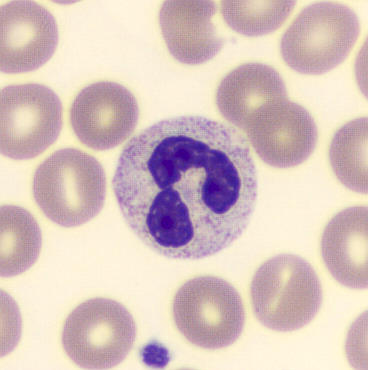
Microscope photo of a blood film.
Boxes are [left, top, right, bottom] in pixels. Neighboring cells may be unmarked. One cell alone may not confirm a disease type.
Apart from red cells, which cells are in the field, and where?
Neutrophil: [111, 113, 260, 263]